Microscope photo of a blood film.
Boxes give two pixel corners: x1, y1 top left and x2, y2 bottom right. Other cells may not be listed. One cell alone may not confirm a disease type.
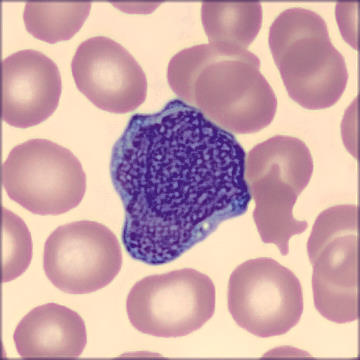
Undifferentiated blast: x1=106 y1=99 x2=250 y2=265